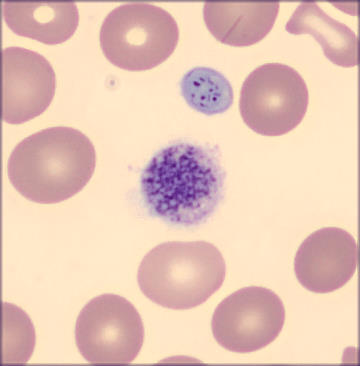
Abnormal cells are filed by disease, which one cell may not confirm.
Blood smear, cell morphology.
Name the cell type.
Giant platelet.